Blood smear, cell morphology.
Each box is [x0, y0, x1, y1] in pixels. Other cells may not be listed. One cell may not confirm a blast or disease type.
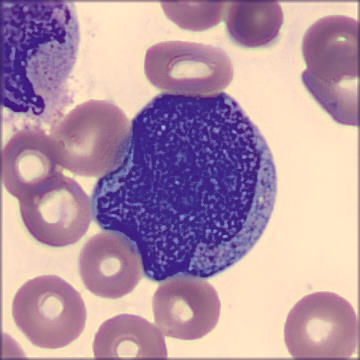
Acute promyelocytic leukemia (AML-M3) cell: [91, 87, 278, 284]